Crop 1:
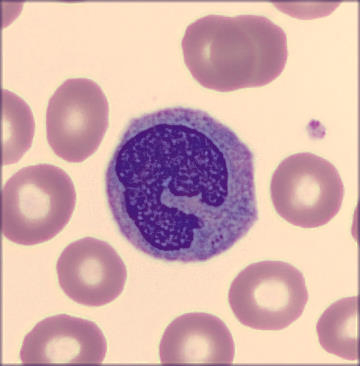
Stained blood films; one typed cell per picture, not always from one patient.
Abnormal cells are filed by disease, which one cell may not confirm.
Monocyte.
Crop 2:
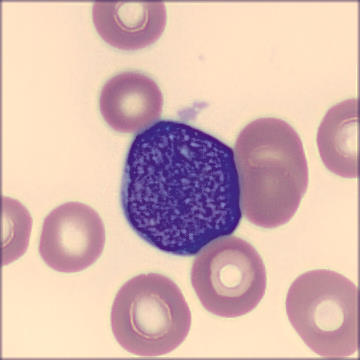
Undifferentiated blast.
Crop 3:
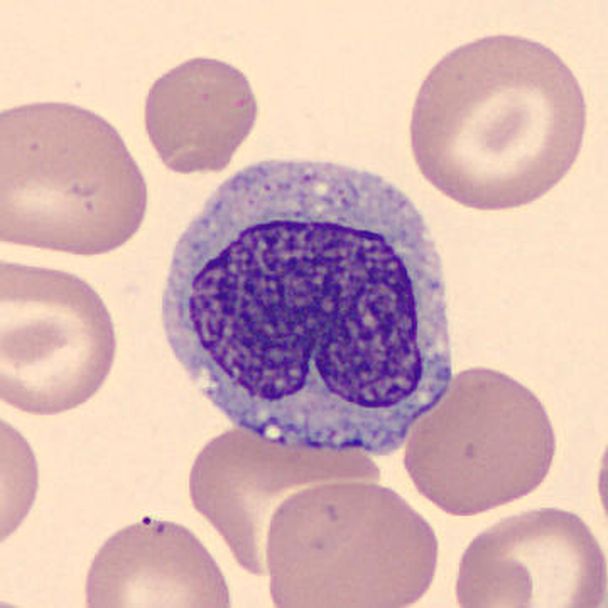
Monocyte.